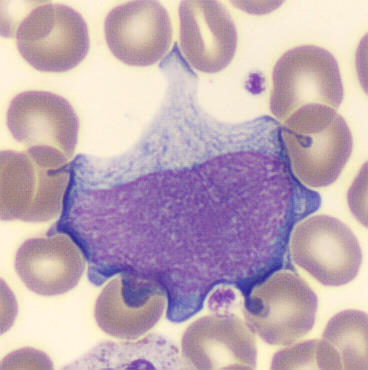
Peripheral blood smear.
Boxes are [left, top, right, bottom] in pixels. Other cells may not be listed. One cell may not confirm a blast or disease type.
[49, 84, 311, 308]: hyperbasophilic/activated lymphocyte